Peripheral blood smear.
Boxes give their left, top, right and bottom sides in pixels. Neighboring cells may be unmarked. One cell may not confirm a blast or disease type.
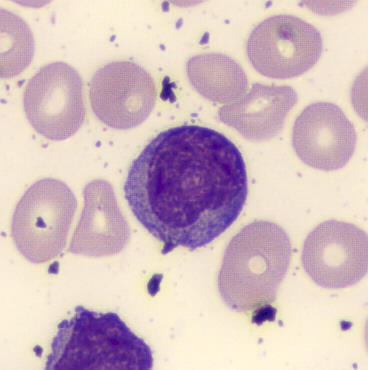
left=122, top=122, right=251, bottom=255: lymphoblast